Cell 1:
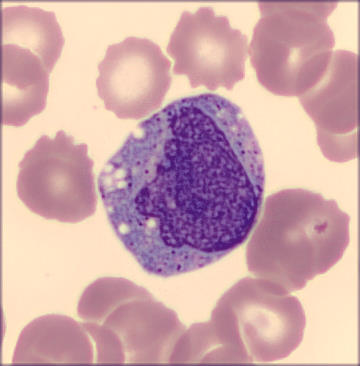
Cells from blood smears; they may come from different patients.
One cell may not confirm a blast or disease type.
Monocyte.
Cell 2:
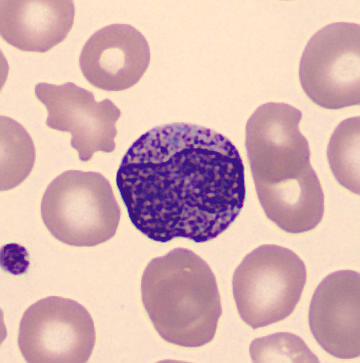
Metamyelocyte.